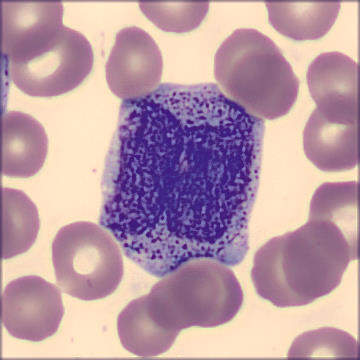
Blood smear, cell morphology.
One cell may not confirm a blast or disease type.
The cell is an acute promyelocytic leukemia (AML-M3) cell.